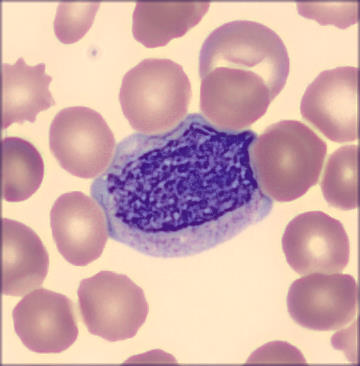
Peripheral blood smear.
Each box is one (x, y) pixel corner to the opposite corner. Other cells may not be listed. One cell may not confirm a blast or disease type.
Myelocyte: (91, 113) to (274, 260)